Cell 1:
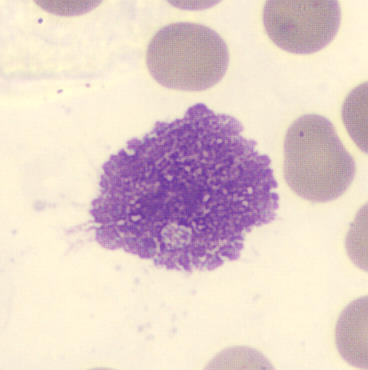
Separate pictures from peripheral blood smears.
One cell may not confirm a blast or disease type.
Lysed cell.
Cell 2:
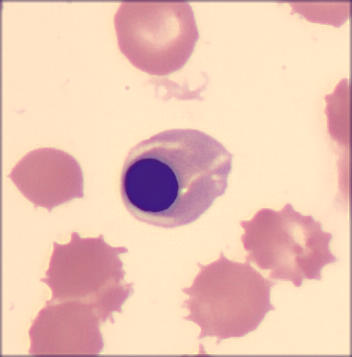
Erythroblast.
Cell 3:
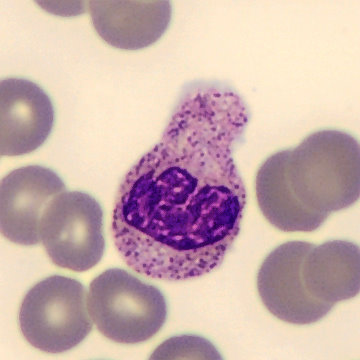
Neutrophil.
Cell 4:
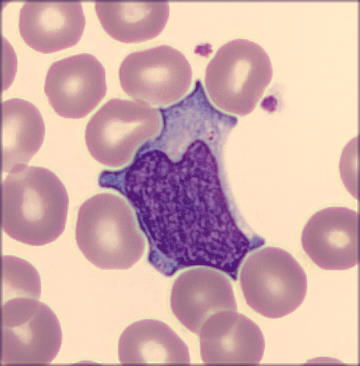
Hyperbasophilic/activated lymphocyte.
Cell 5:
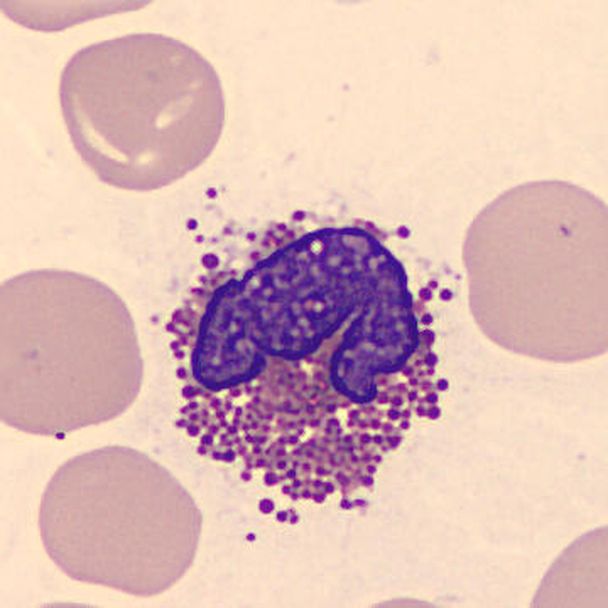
Eosinophil.
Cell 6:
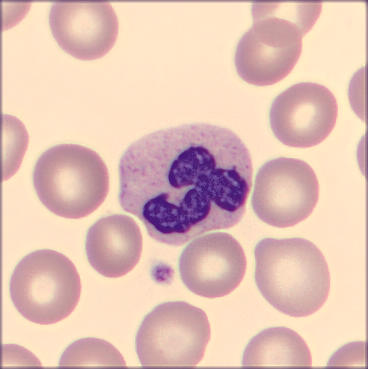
Neutrophil.
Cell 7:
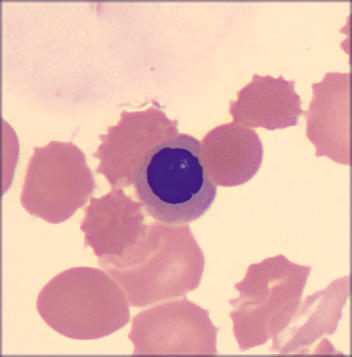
Erythroblast.
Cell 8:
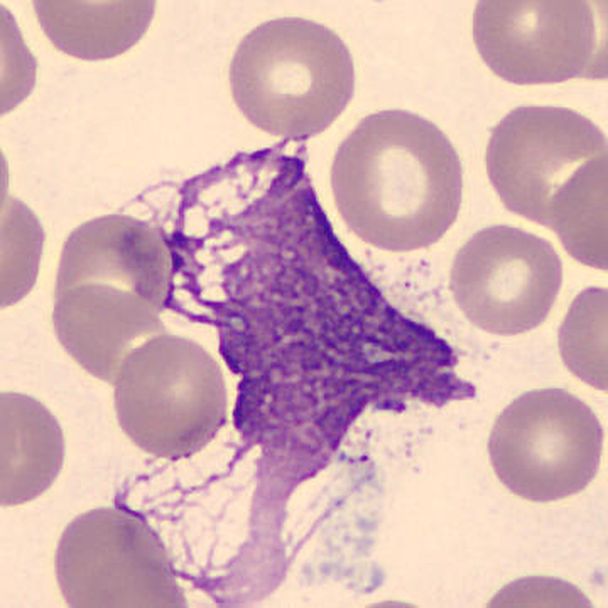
Lysed cell.